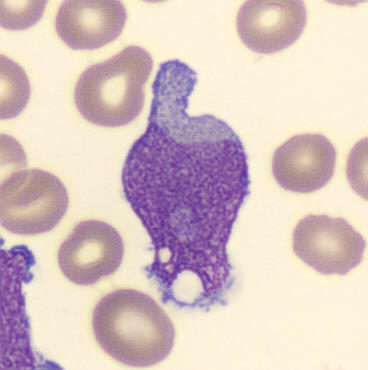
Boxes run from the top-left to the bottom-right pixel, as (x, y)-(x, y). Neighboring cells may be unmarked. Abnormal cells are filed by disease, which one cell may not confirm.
Microscope photo of a blood film.
(118, 100)-(253, 312): undifferentiated blast